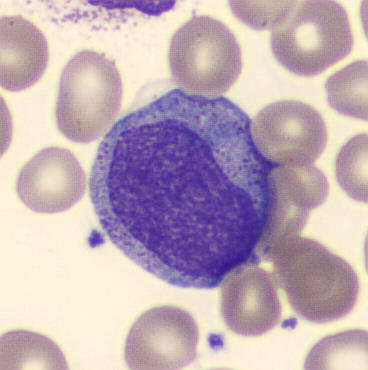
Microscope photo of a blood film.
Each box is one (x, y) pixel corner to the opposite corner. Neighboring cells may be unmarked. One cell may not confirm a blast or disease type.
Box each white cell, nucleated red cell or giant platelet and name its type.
Hyperbasophilic/activated lymphocyte: (87, 83) to (277, 292)